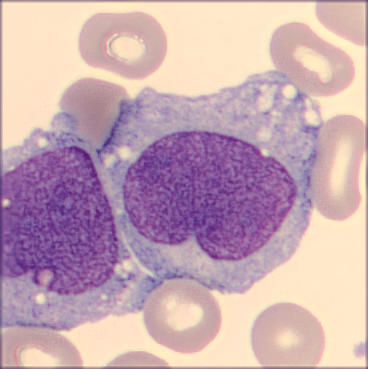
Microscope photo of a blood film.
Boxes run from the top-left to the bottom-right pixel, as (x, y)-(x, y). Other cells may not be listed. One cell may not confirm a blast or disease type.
(102, 70)-(324, 297): monoblast